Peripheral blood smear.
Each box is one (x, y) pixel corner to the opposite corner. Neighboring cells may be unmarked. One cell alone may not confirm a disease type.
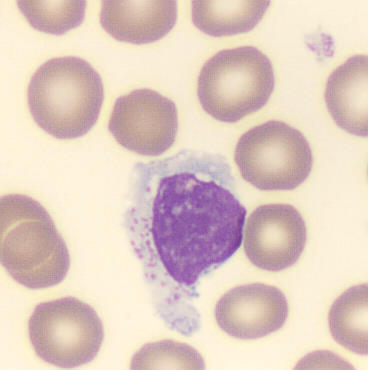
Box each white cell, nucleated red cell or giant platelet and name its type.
Large granular lymphocyte: (124, 145) to (246, 333)